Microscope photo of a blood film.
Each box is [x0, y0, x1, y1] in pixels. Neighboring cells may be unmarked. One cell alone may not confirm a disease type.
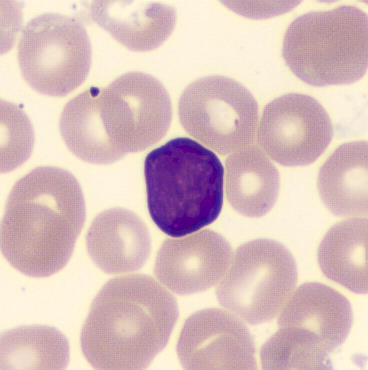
Follicular lymphoma cell: [143, 137, 224, 237]